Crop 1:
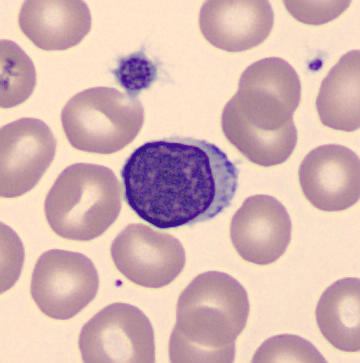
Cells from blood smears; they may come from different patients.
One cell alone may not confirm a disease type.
Chronic lymphocytic leukemia cell.
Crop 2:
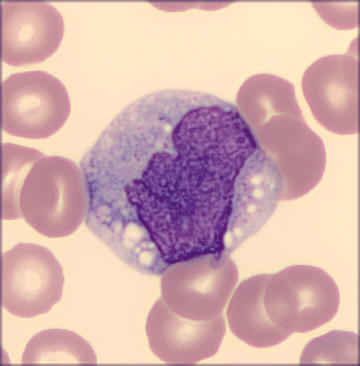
Monocyte.
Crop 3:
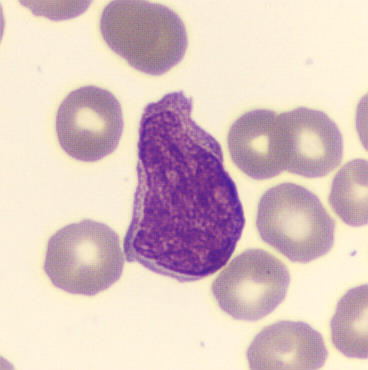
Acute promyelocytic leukemia (AML-M3) cell.
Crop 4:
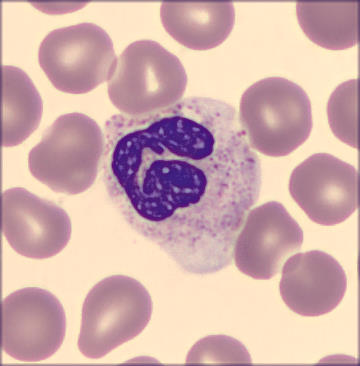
Neutrophil.
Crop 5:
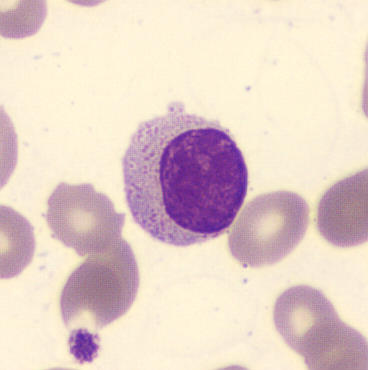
Large granular lymphocyte.
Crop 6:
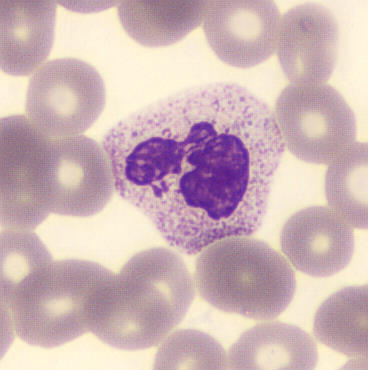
Neutrophil.
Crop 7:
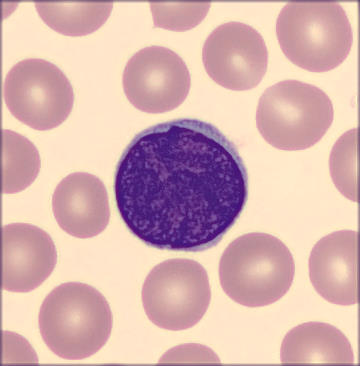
Sézary cell.
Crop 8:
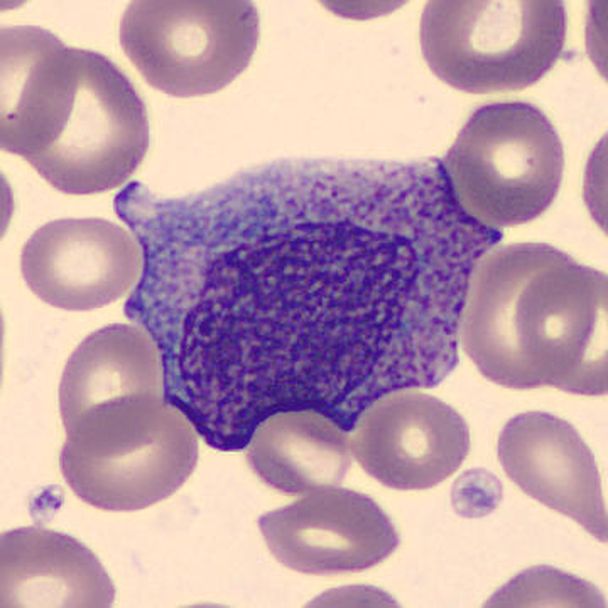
Promyelocyte.